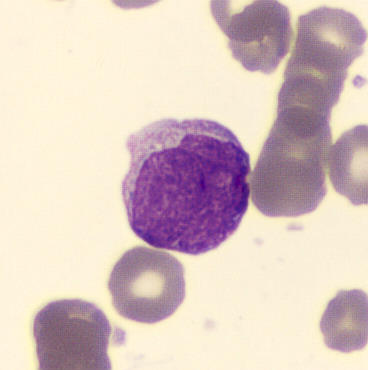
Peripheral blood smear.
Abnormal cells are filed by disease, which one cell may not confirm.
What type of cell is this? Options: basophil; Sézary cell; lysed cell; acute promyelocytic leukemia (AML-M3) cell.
Acute promyelocytic leukemia (AML-M3) cell.